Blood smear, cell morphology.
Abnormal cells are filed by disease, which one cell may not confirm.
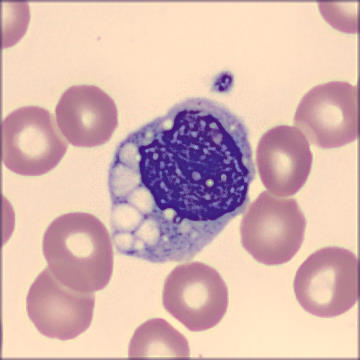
This is a monocyte.